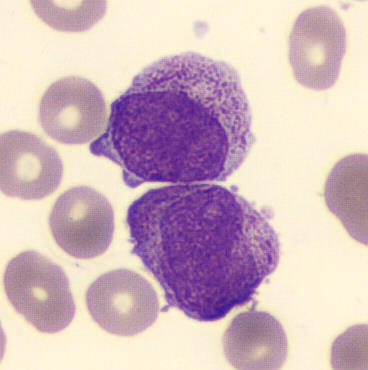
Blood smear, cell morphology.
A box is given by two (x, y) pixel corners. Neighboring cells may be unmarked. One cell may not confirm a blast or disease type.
Acute promyelocytic leukemia (AML-M3) cell: (90, 48)-(258, 189)
Acute promyelocytic leukemia (AML-M3) cell: (125, 180)-(280, 323)